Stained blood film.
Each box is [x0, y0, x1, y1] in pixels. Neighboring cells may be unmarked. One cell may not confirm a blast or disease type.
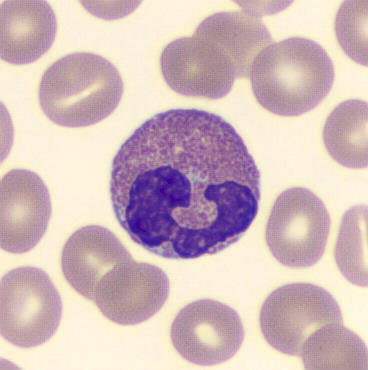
Eosinophil: [107, 104, 264, 260]